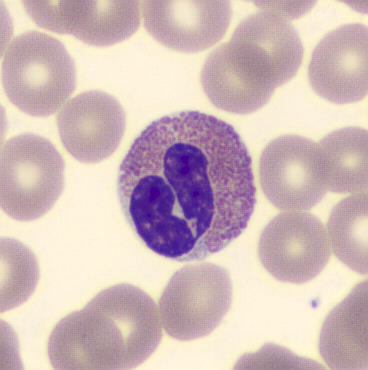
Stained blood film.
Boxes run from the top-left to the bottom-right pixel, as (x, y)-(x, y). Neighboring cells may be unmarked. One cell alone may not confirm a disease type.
(115, 108)-(259, 262): eosinophil